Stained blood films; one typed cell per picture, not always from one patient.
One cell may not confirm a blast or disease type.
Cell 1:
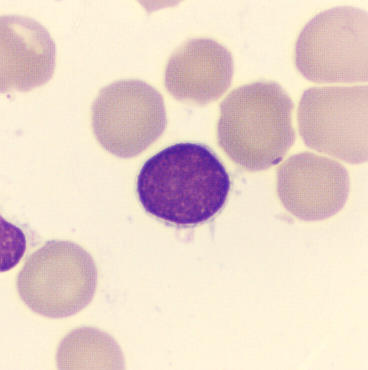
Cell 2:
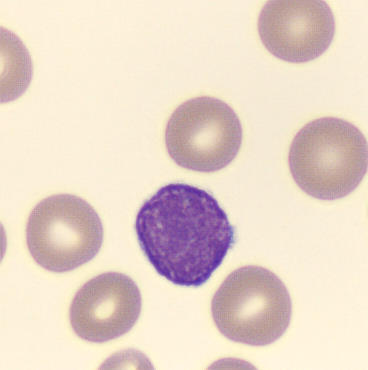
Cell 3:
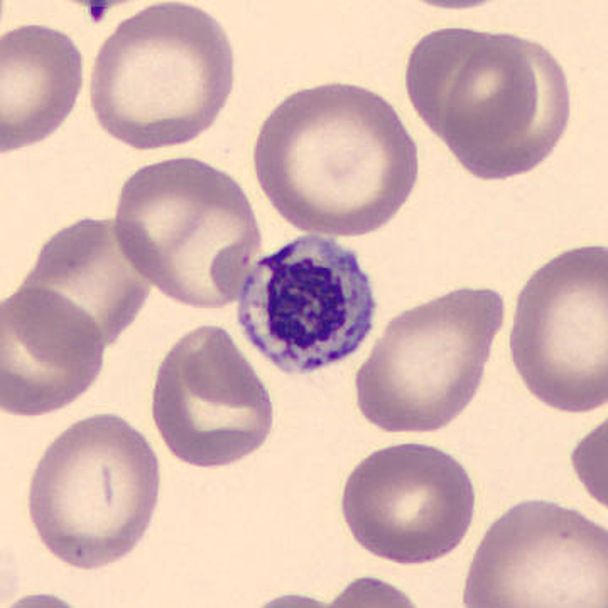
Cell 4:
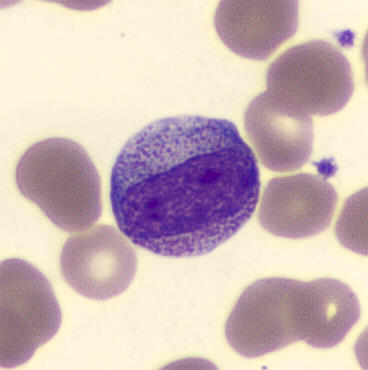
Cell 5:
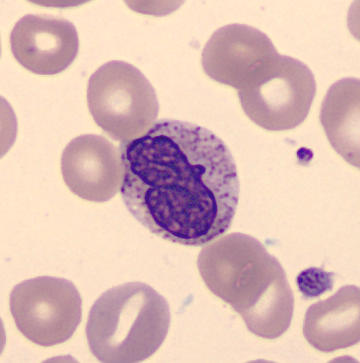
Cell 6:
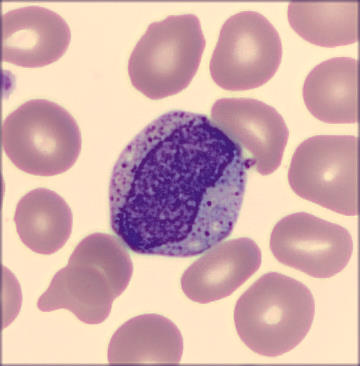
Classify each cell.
Cell 1: follicular lymphoma cell
Cell 2: follicular lymphoma cell
Cell 3: giant platelet
Cell 4: promyelocyte
Cell 5: metamyelocyte
Cell 6: metamyelocyte